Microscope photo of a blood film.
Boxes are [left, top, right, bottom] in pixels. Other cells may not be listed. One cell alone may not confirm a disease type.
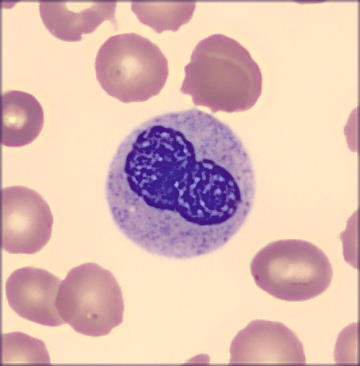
[101, 108, 255, 262]: metamyelocyte